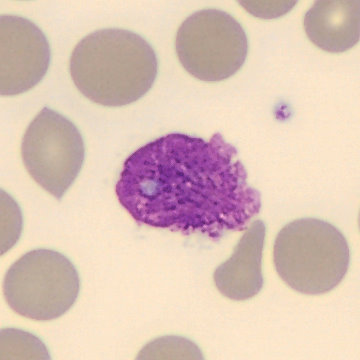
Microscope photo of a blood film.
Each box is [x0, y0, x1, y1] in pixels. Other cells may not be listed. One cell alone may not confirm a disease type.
Lysed cell: [112, 128, 261, 240]